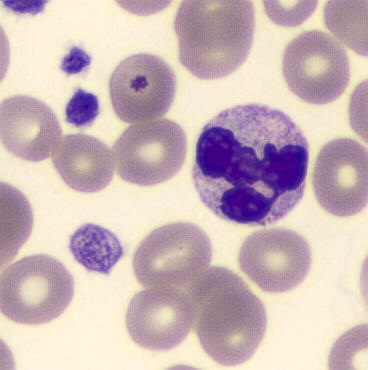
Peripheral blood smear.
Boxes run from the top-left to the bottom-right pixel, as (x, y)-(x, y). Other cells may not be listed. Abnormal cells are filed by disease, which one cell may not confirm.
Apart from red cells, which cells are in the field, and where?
Neutrophil: (194, 90)-(316, 216)